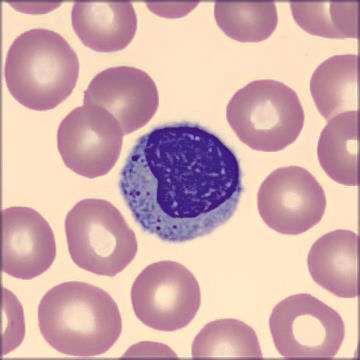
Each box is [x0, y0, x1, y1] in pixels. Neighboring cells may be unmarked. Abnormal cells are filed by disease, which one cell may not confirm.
Stained blood film.
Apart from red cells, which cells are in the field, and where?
Large granular lymphocyte: [119, 119, 245, 244]